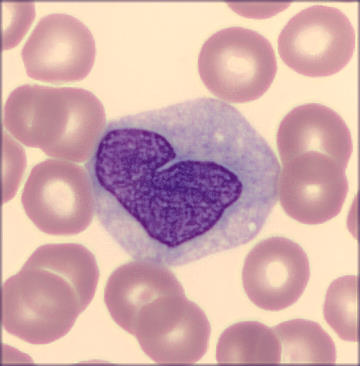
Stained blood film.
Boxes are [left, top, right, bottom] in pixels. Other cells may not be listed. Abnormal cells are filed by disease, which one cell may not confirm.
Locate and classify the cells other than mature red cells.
Monocyte: [87, 96, 280, 269]